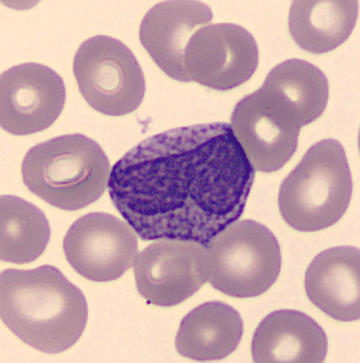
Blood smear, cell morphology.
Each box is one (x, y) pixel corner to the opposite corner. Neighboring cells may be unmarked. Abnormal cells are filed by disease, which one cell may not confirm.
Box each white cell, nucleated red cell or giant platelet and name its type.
Metamyelocyte: (107, 121) to (256, 247)